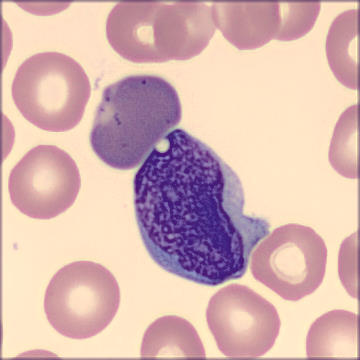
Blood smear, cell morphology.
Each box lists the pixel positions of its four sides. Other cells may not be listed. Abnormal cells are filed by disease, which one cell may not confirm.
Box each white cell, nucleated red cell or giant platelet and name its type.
Undifferentiated blast: left=129, top=128, right=257, bottom=291